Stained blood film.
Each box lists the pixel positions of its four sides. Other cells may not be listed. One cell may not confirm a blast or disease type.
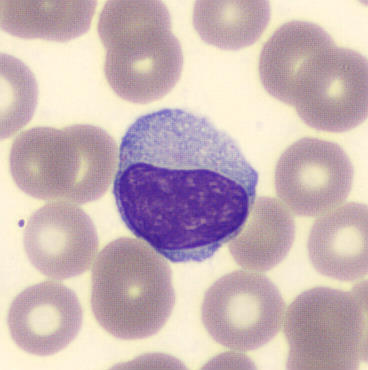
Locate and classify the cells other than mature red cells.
Hyperbasophilic/activated lymphocyte: left=112, top=107, right=260, bottom=265